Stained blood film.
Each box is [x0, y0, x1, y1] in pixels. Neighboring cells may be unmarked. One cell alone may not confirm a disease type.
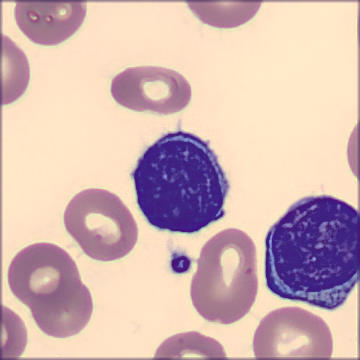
[131, 130, 230, 233]: lymphocyte
[264, 192, 359, 311]: lymphocyte